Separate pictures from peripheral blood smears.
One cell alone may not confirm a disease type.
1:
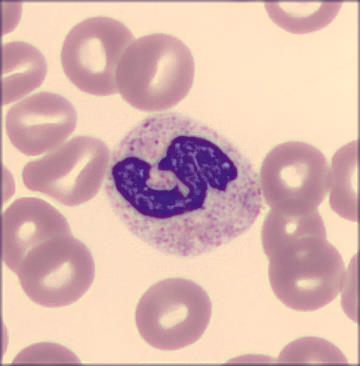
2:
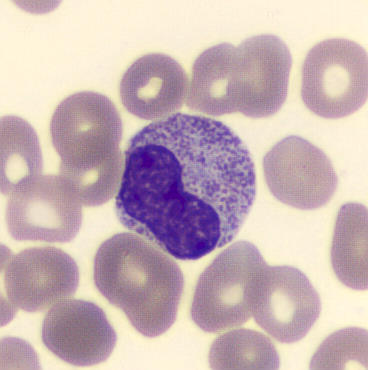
1: neutrophil
2: metamyelocyte